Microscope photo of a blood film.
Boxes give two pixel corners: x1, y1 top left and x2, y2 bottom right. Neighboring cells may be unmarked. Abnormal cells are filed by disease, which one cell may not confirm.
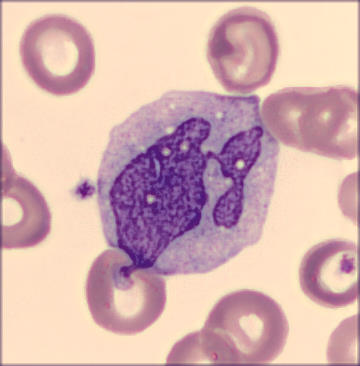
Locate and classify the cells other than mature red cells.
Monocyte: x1=96 y1=87 x2=278 y2=279